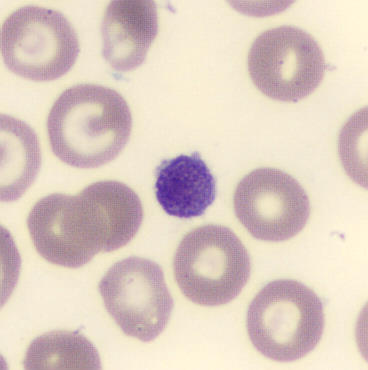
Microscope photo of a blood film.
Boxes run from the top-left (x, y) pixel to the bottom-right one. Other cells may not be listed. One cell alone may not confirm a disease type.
(151, 152) to (218, 220): giant platelet